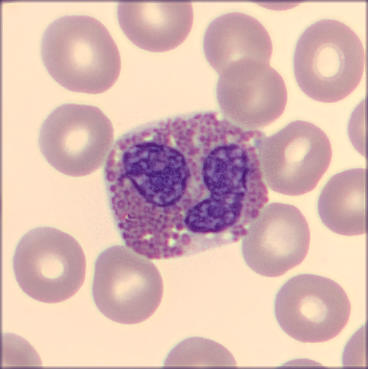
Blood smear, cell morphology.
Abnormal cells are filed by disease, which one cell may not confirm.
Classified as an eosinophil.